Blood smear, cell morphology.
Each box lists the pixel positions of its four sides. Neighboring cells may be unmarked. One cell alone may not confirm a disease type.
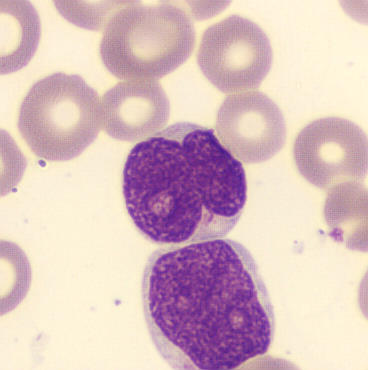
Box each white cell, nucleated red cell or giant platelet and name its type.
Myeloblast: left=120, top=119, right=249, bottom=245
Myeloblast: left=140, top=234, right=277, bottom=370